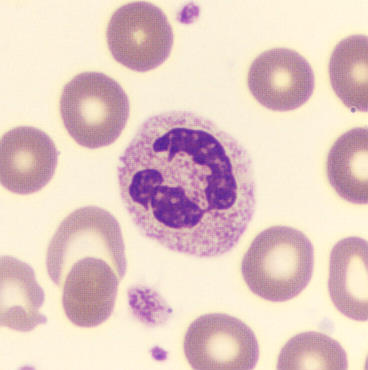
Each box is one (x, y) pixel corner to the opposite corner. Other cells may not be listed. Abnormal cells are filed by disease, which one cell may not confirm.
Microscope photo of a blood film.
Neutrophil: (115, 106) to (260, 259)